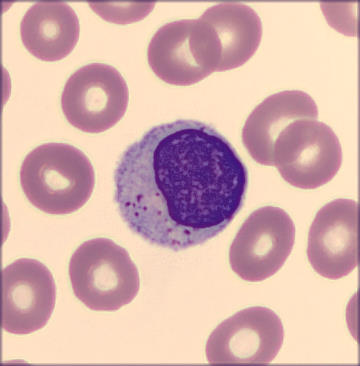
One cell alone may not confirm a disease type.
Blood smear, cell morphology.
Cell type: large granular lymphocyte.